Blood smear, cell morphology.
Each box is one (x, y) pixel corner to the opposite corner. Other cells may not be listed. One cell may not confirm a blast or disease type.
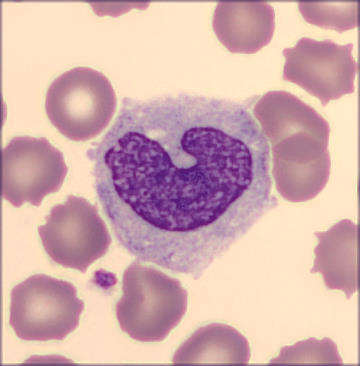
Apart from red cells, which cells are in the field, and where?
Monocyte: (90, 89) to (273, 278)